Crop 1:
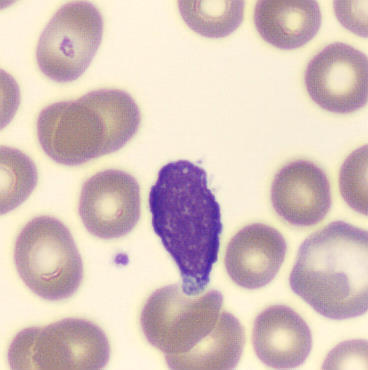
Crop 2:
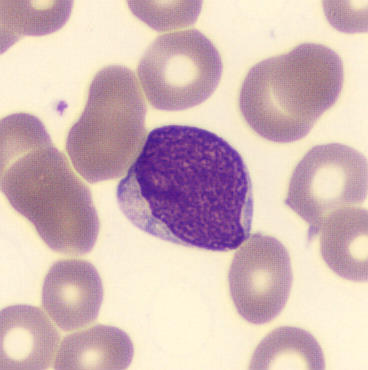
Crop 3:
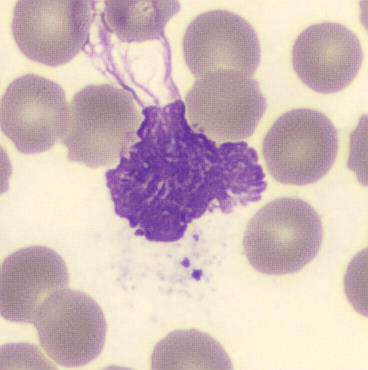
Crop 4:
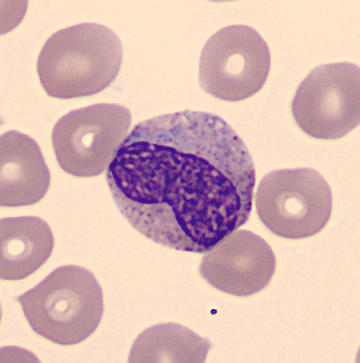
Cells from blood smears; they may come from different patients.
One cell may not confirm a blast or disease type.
Crop 1: lymphoblast
Crop 2: undifferentiated blast
Crop 3: lysed cell
Crop 4: metamyelocyte